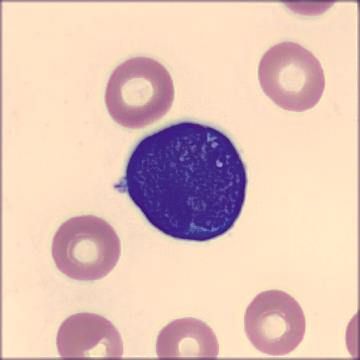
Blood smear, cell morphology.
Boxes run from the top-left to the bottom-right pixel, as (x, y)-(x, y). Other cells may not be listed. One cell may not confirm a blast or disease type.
Acute promyelocytic leukemia (AML-M3) cell: (120, 117)-(250, 244)